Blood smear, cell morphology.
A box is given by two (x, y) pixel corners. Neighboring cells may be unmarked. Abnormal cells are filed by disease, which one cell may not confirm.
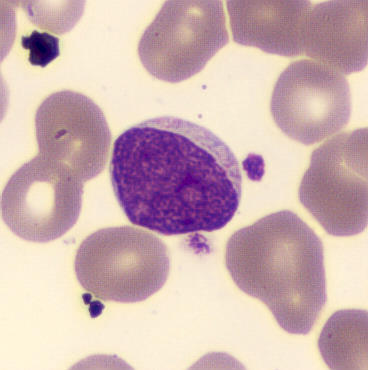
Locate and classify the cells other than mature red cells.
Myeloblast: (110, 114)-(241, 236)